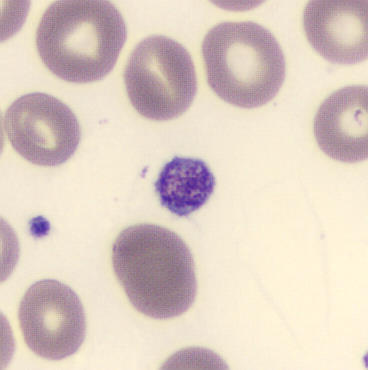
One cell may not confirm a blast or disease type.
Peripheral blood smear.
Classified as a giant platelet.